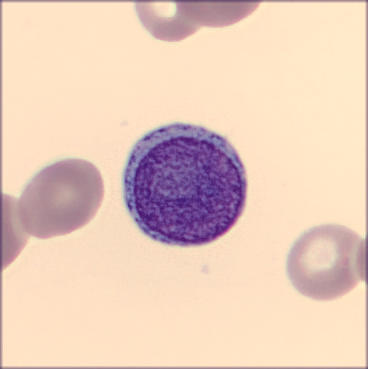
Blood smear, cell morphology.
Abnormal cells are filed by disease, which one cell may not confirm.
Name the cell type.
Undifferentiated blast.